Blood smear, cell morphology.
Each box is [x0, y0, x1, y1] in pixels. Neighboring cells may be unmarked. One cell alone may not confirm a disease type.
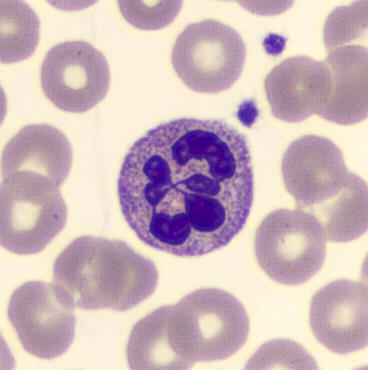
Neutrophil: [115, 115, 258, 261]